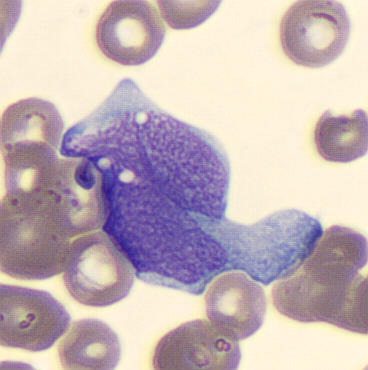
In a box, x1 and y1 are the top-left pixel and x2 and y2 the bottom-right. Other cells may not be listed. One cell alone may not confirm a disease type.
Blood smear, cell morphology.
Monoblast: x1=59 y1=83 x2=236 y2=296